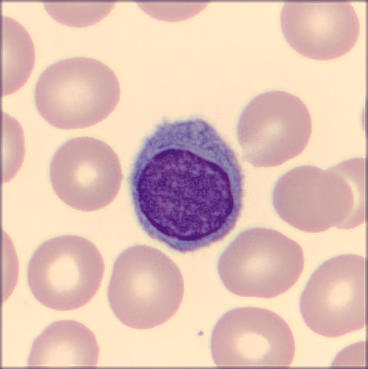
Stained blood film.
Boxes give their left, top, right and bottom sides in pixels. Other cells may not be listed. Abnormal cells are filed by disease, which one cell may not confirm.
left=127, top=117, right=244, bottom=254: lymphocyte